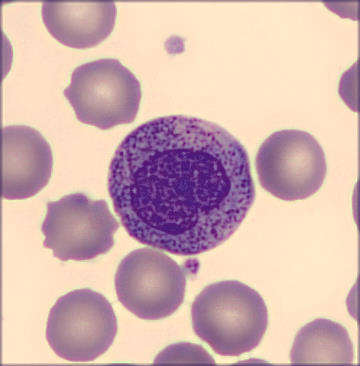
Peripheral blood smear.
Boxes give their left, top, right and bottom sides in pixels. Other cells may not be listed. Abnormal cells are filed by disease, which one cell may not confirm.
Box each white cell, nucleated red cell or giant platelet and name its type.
Myelocyte: left=106, top=114, right=256, bottom=258